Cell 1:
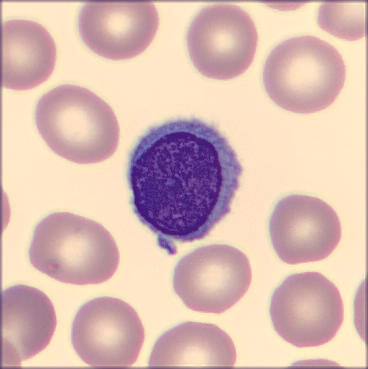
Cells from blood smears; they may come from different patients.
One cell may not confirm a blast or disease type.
Lymphocyte.
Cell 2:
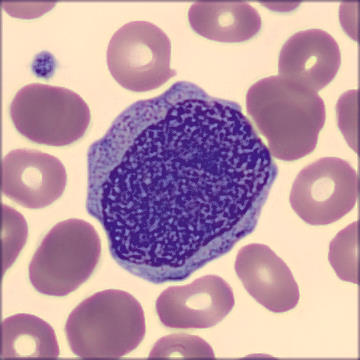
Acute promyelocytic leukemia (AML-M3) cell.